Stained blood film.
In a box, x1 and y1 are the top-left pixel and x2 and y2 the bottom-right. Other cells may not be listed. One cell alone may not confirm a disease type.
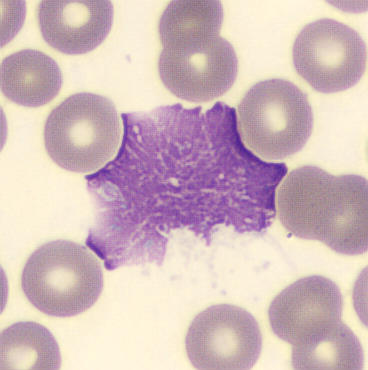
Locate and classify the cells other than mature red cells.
Lysed cell: x1=81 y1=98 x2=281 y2=270